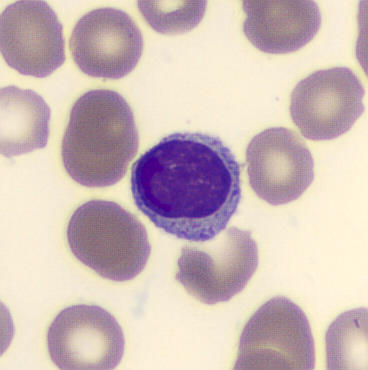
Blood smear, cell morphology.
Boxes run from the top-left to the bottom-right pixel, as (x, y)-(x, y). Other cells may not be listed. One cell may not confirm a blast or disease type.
(130, 127)-(244, 242): large granular lymphocyte